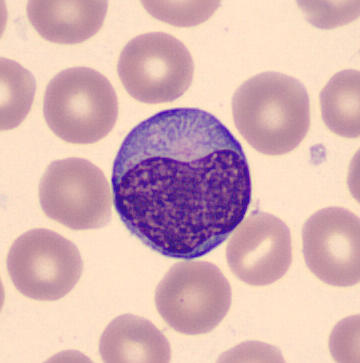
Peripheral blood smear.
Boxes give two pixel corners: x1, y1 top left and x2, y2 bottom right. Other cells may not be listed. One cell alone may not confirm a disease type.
x1=109 y1=106 x2=253 y2=260: hyperbasophilic/activated lymphocyte